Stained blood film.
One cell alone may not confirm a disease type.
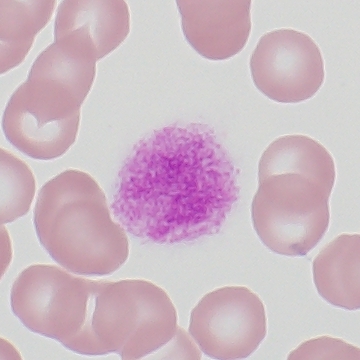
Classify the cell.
The cell is a giant platelet.